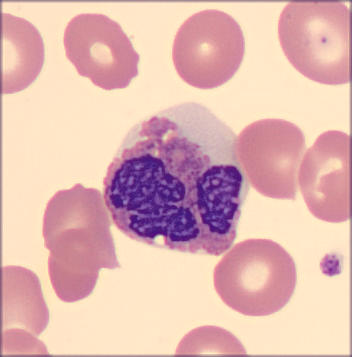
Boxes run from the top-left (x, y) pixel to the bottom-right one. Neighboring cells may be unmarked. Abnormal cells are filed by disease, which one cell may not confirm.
Microscope photo of a blood film.
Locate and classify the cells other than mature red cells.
Eosinophil: (101, 105) to (245, 257)